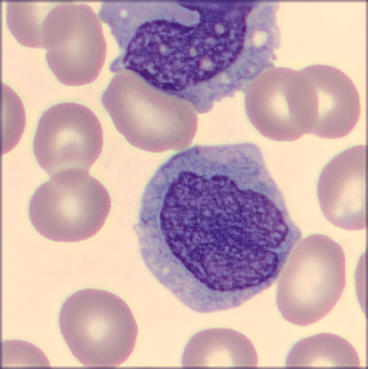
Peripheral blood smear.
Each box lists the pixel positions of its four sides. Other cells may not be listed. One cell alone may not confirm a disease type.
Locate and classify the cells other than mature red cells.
Monocyte: left=87, top=0, right=276, bottom=106
Monocyte: left=132, top=142, right=298, bottom=313